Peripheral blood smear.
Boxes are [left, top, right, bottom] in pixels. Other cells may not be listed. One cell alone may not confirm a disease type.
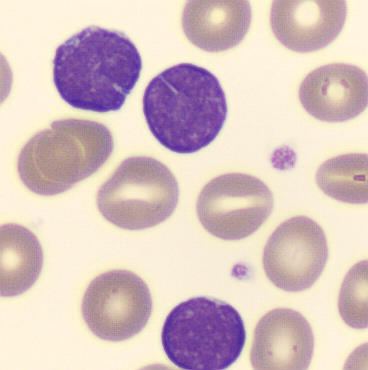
[50, 23, 142, 112]: follicular lymphoma cell
[141, 60, 228, 153]: follicular lymphoma cell
[159, 291, 246, 369]: follicular lymphoma cell
3 cells are marked: follicular lymphoma cell (3).